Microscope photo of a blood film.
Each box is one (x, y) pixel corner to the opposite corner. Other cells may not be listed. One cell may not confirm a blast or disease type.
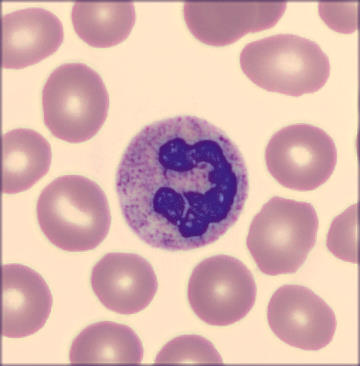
(113, 113) to (251, 254): neutrophil